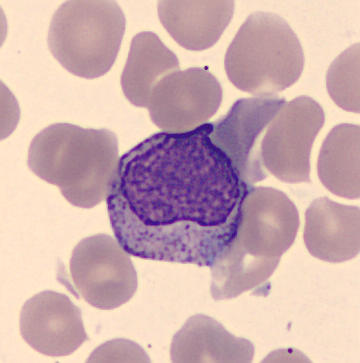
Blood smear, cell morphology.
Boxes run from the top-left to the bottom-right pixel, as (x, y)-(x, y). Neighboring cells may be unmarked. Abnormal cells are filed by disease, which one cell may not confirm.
Myelocyte: (101, 123)-(248, 267)